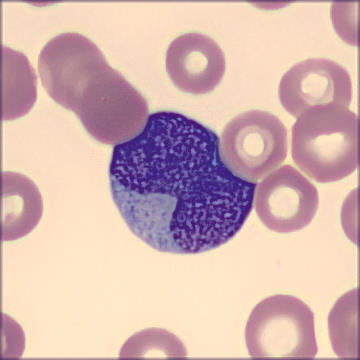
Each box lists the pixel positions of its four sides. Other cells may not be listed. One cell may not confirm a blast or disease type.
Stained blood film.
left=106, top=109, right=256, bottom=257: myeloblast